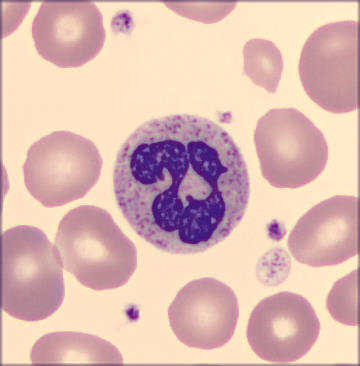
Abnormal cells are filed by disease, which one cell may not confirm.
Microscope photo of a blood film.
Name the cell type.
The cell is a neutrophil.